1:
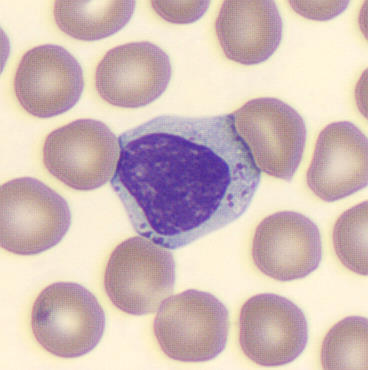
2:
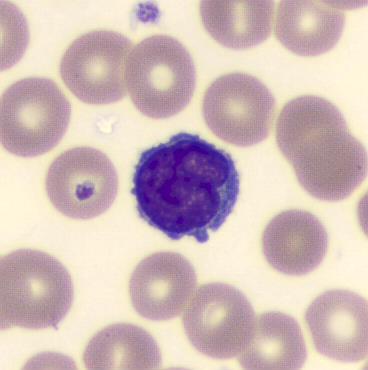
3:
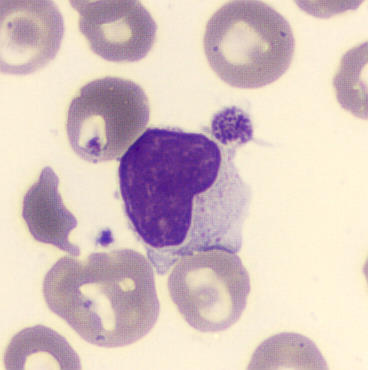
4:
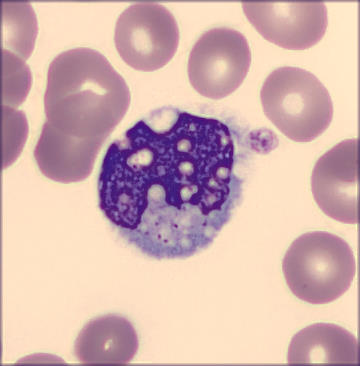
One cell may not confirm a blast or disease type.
Separate pictures from peripheral blood smears.
1: large granular lymphocyte
2: lymphocyte
3: large granular lymphocyte
4: monocyte